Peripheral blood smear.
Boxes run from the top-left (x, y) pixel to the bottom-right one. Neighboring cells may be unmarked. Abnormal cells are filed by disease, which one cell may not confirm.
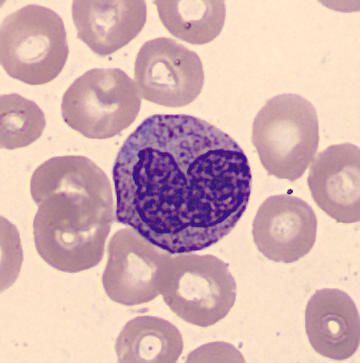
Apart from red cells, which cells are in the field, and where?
Metamyelocyte: (109, 112) to (254, 256)